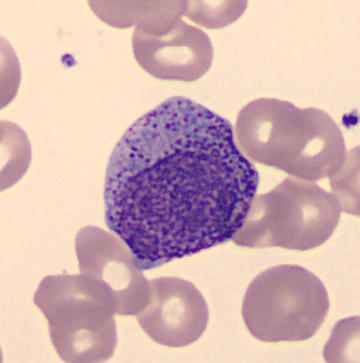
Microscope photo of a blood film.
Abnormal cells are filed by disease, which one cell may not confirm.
The cell is a promyelocyte.